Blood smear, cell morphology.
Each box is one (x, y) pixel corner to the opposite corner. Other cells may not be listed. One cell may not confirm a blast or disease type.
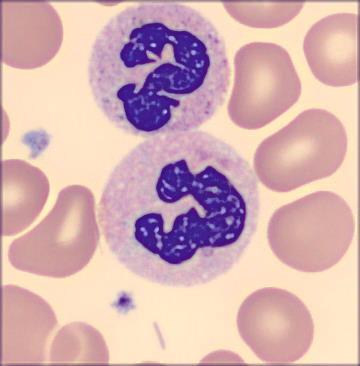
(85, 2) to (229, 139): neutrophil
(98, 129) to (259, 288): neutrophil